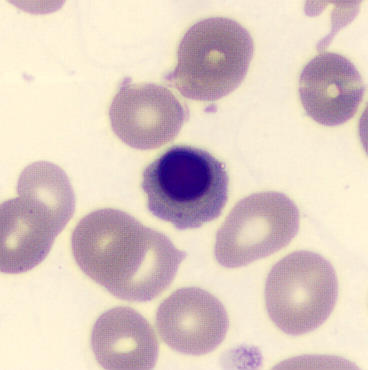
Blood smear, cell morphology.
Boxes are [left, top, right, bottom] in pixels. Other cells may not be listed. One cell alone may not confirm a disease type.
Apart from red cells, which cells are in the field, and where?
Erythroblast: [139, 143, 231, 228]